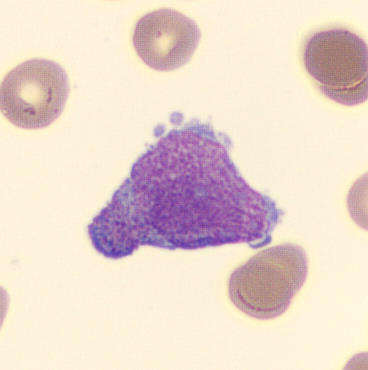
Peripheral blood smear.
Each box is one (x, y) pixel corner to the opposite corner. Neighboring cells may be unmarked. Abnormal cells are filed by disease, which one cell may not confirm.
(87, 118) to (280, 259): acute promyelocytic leukemia (AML-M3) cell